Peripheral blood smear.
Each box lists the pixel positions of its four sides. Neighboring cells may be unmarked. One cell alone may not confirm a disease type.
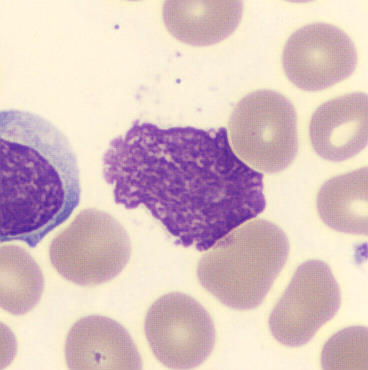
left=101, top=119, right=266, bottom=252: lysed cell